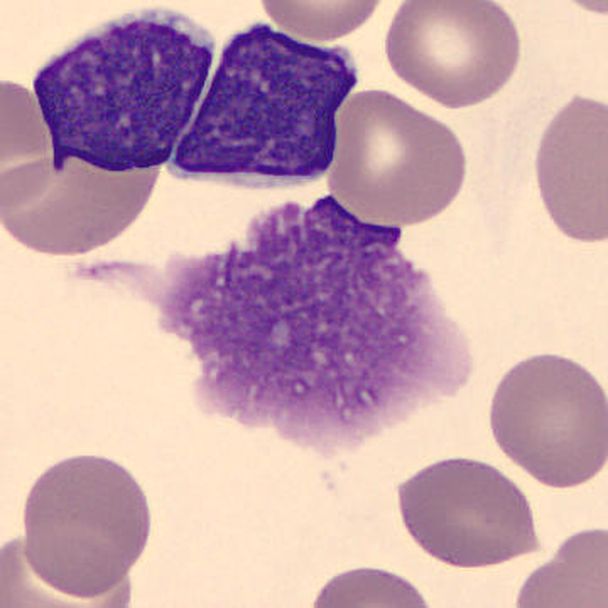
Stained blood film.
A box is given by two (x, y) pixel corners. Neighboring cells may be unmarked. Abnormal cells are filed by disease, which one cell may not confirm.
Chronic lymphocytic leukemia cell: (36, 12)-(168, 164)
Lysed cell: (163, 194)-(473, 454)
Chronic lymphocytic leukemia cell: (196, 24)-(376, 152)
3 cells are marked: chronic lymphocytic leukemia cell (2) and lysed cell (1).